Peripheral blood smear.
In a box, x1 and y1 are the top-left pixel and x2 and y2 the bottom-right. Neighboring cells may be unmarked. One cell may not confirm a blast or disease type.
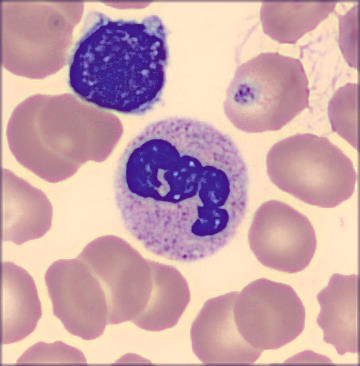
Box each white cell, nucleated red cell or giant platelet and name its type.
Lymphocyte: x1=66 y1=7 x2=170 y2=116
Neutrophil: x1=112 y1=116 x2=251 y2=264